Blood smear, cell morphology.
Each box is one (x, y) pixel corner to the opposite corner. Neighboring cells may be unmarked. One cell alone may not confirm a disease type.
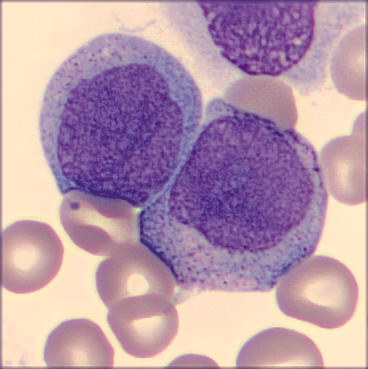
Monoblast: (37, 33) to (203, 212)
Monoblast: (137, 96) to (327, 295)